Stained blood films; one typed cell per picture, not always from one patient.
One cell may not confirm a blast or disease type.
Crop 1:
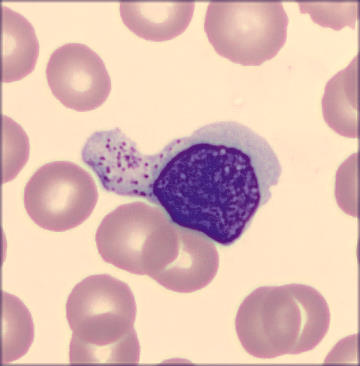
Large granular lymphocyte.
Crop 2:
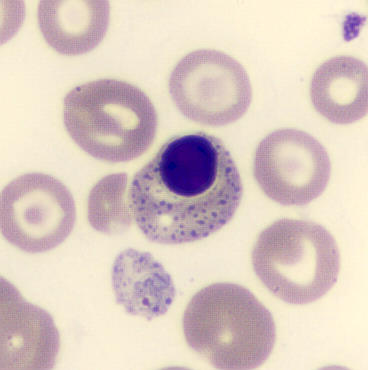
Erythroblast.